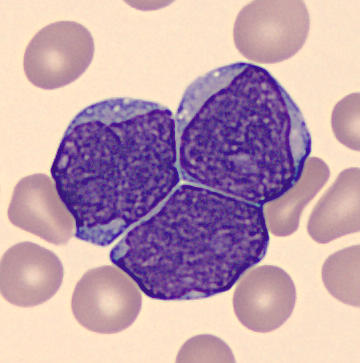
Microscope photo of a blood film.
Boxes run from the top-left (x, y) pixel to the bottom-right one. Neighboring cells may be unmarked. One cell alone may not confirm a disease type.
3 cells are marked: lymphoblast (3).
Lymphoblast: (50, 97) to (177, 245)
Lymphoblast: (114, 183) to (264, 301)
Lymphoblast: (176, 64) to (314, 217)